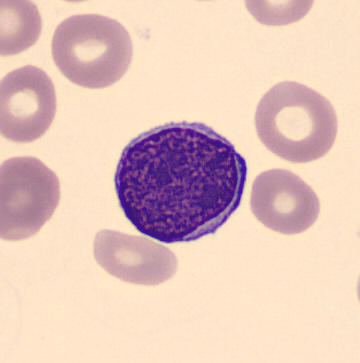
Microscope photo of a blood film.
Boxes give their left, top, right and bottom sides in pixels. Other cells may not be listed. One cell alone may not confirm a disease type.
left=111, top=118, right=247, bottom=245: lymphoblast